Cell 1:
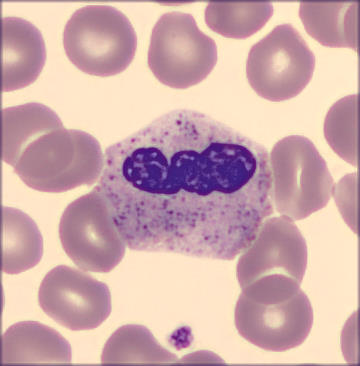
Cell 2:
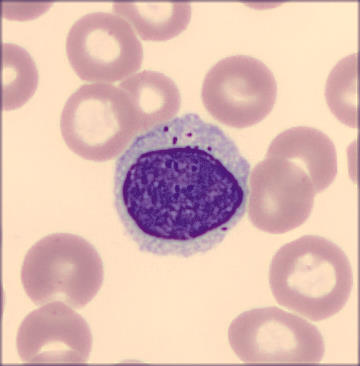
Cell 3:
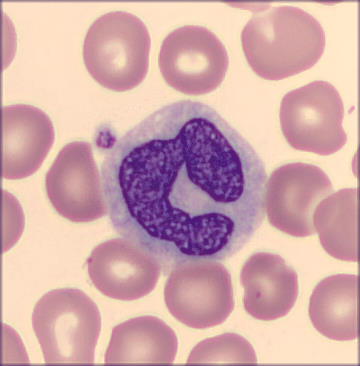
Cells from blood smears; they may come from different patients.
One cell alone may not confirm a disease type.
Cell 1: neutrophil
Cell 2: large granular lymphocyte
Cell 3: monocyte